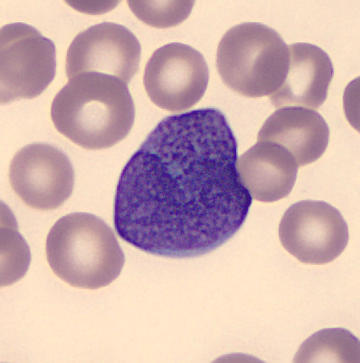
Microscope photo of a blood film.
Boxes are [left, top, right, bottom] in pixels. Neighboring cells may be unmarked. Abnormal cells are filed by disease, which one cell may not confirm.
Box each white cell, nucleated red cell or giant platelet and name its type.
Acute promyelocytic leukemia (AML-M3) cell: [111, 107, 253, 260]